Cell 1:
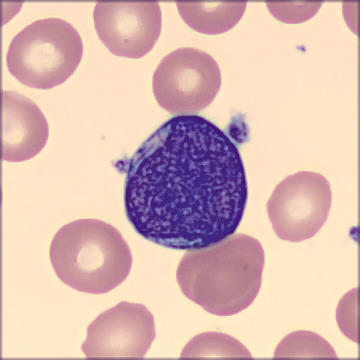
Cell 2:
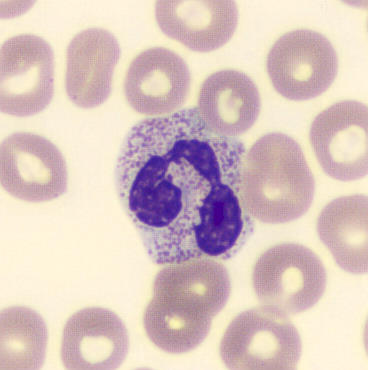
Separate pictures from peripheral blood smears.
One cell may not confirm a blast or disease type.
Cell 1: undifferentiated blast
Cell 2: neutrophil